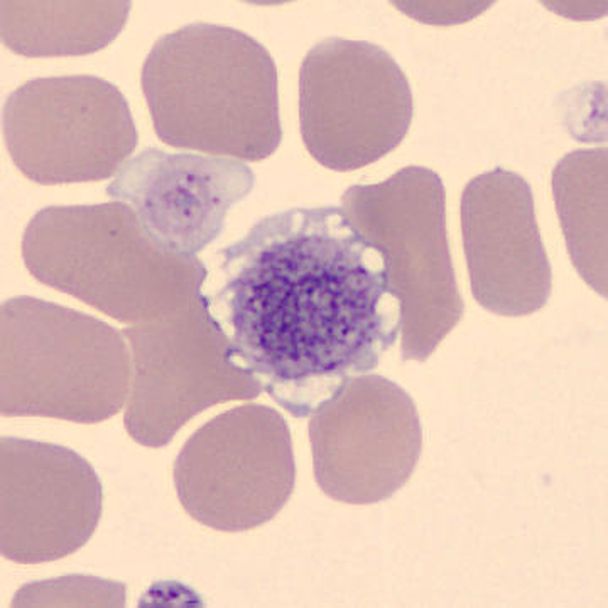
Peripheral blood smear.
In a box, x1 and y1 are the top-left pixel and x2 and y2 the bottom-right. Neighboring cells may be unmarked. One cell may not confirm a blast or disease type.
Giant platelet: x1=220 y1=202 x2=389 y2=414